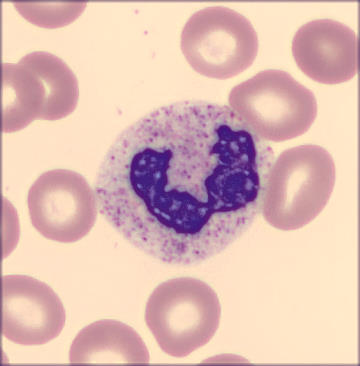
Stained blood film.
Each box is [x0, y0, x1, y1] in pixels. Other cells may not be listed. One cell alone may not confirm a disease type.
Neutrophil: [95, 96, 261, 268]